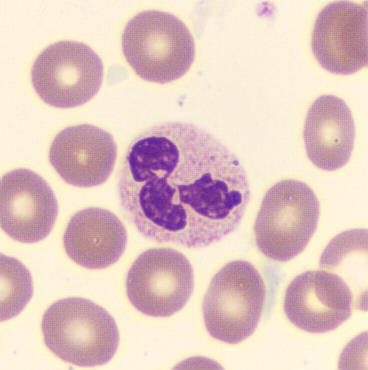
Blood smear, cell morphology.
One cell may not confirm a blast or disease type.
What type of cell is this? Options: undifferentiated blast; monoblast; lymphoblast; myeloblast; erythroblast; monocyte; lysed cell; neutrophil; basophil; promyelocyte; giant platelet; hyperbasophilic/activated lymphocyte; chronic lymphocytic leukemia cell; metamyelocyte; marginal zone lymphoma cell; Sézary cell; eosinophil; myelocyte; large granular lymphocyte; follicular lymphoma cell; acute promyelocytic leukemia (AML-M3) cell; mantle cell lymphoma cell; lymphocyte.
This is a neutrophil.